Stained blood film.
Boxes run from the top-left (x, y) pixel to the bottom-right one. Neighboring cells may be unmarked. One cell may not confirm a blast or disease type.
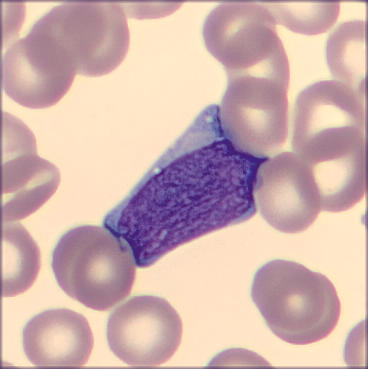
Undifferentiated blast: (101, 104) to (266, 268)